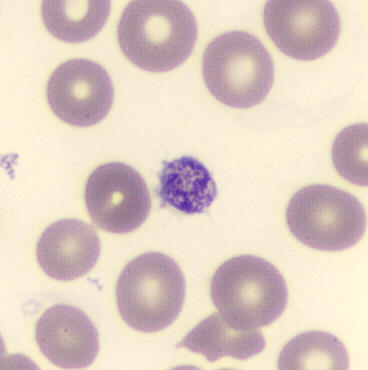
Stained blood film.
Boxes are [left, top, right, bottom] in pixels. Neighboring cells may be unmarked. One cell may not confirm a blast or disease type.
[155, 147, 213, 214]: giant platelet